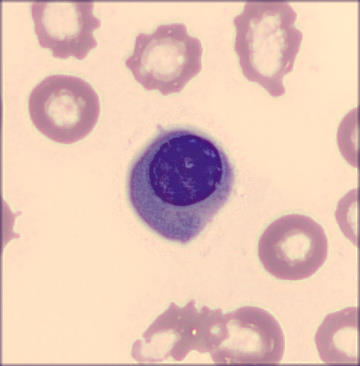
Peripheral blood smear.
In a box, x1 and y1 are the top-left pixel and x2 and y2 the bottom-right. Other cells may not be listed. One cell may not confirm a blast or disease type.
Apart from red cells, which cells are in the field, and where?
Erythroblast: x1=126 y1=125 x2=235 y2=244